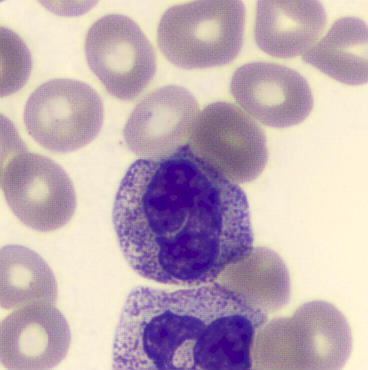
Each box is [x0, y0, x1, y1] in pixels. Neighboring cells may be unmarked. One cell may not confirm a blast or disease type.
Blood smear, cell morphology.
Metamyelocyte: [108, 142, 255, 288]